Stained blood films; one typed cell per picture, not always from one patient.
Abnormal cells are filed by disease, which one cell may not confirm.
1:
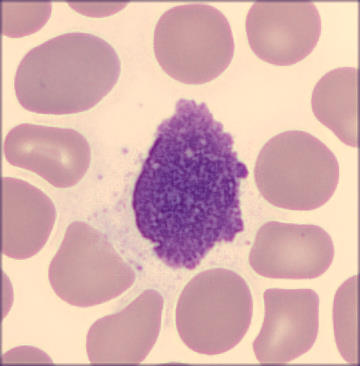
Lysed cell.
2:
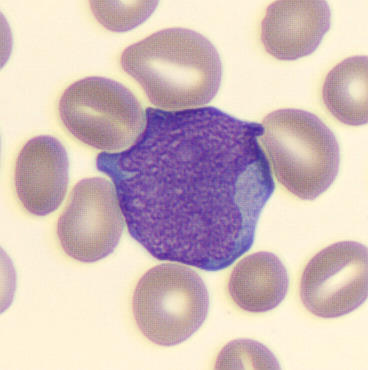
Myeloblast.
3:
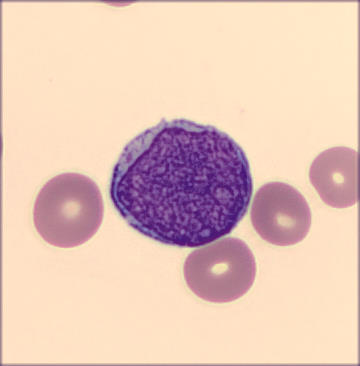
Lymphoblast.
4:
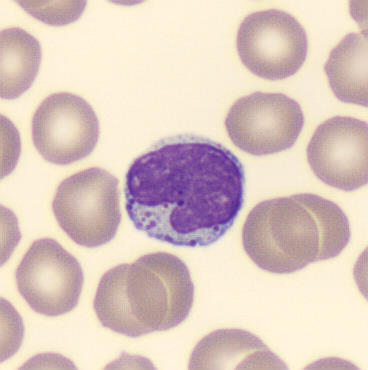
Large granular lymphocyte.
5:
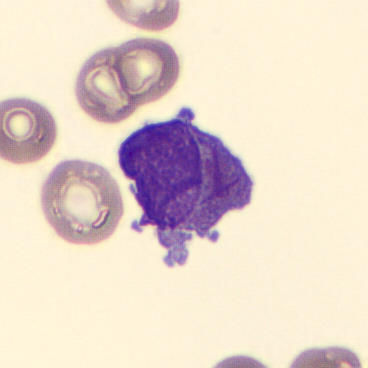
Acute promyelocytic leukemia (AML-M3) cell.
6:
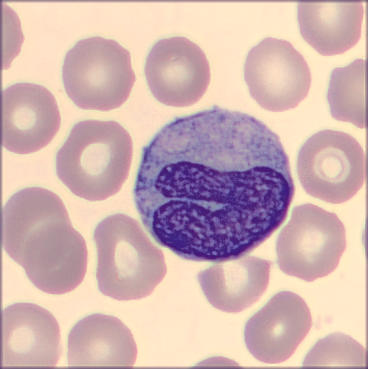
Monocyte.
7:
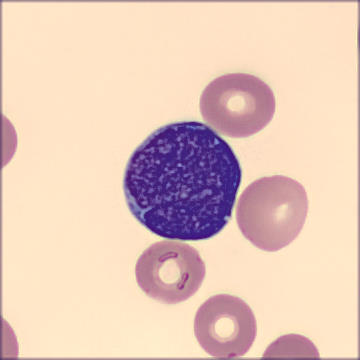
Lymphoblast.
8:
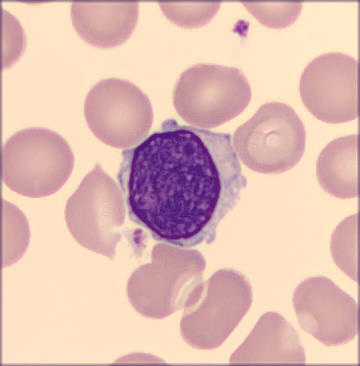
Lymphocyte.